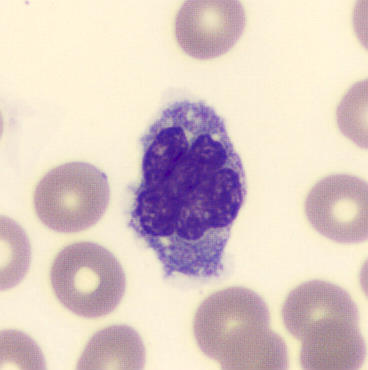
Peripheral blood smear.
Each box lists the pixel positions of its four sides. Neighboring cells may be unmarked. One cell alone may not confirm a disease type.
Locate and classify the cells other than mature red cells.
Monocyte: left=123, top=92, right=251, bottom=290